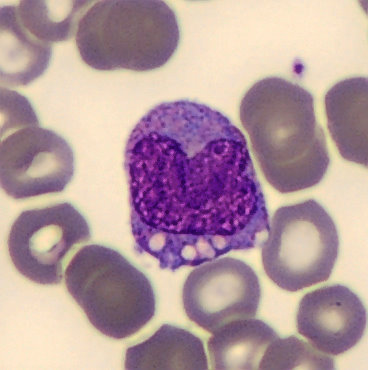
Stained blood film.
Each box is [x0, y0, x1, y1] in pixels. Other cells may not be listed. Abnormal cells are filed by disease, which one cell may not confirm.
Monocyte: [118, 98, 270, 275]